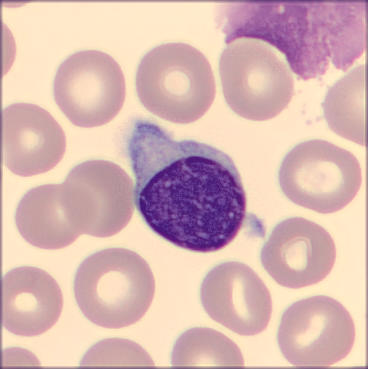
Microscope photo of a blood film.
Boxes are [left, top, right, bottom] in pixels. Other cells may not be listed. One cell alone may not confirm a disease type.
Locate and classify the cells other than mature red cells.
Chronic lymphocytic leukemia cell: [129, 128, 246, 253]
Chronic lymphocytic leukemia cell: [202, 0, 357, 85]